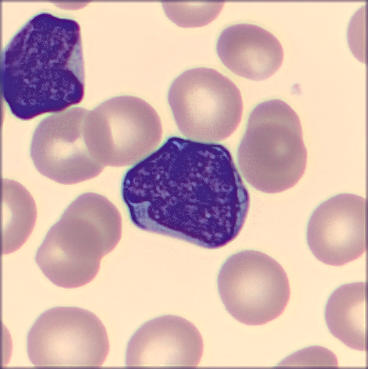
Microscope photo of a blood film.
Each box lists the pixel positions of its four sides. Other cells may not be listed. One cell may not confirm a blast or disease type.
left=1, top=9, right=85, bottom=119: chronic lymphocytic leukemia cell
left=120, top=134, right=250, bottom=249: chronic lymphocytic leukemia cell